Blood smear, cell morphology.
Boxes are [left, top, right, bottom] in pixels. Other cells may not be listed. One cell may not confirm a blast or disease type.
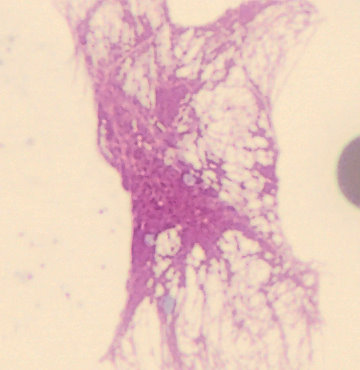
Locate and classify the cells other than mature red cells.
Lysed cell: [86, 8, 323, 362]